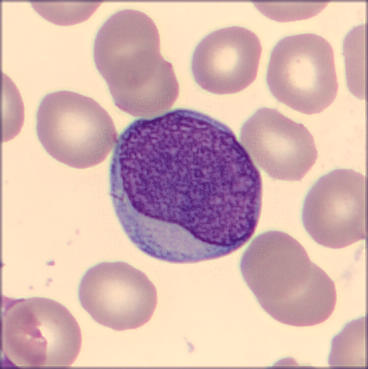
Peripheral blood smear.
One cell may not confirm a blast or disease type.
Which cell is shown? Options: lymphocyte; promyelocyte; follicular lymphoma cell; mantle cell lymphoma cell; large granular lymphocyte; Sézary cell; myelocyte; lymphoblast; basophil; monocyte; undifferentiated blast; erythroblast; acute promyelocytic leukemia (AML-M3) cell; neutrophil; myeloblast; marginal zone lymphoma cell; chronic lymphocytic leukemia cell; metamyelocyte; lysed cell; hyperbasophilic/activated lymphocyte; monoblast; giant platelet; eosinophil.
Myeloblast.